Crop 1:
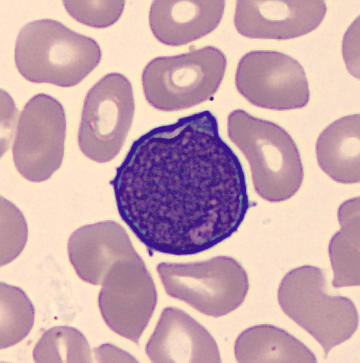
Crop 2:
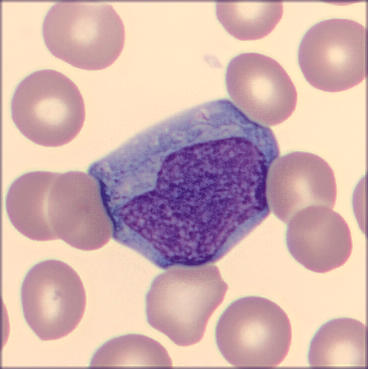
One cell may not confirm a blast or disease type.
Stained blood films; one typed cell per picture, not always from one patient.
Crop 1: myeloblast
Crop 2: hyperbasophilic/activated lymphocyte